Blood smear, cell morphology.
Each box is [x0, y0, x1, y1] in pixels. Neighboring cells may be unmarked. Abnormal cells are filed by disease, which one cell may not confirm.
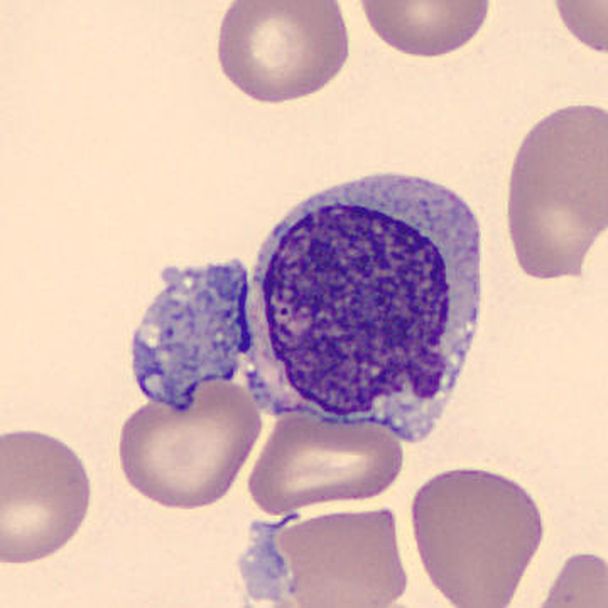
[251, 161, 486, 432]: monoblast